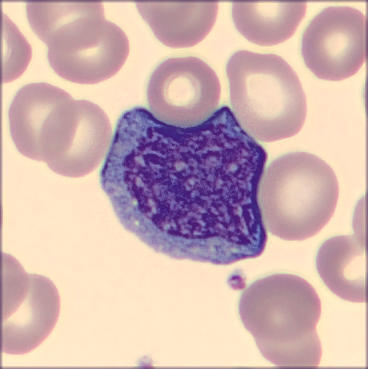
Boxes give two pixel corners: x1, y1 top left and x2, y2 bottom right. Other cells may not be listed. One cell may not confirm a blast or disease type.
Blood smear, cell morphology.
x1=97 y1=103 x2=271 y2=267: hyperbasophilic/activated lymphocyte